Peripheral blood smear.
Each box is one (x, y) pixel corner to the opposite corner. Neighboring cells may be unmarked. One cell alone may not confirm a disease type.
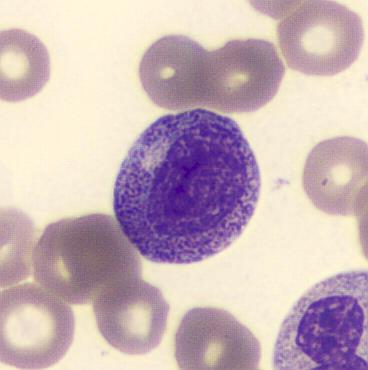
(111, 107) to (264, 267): promyelocyte